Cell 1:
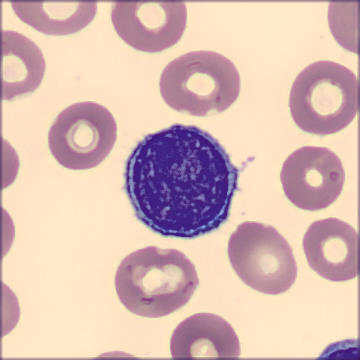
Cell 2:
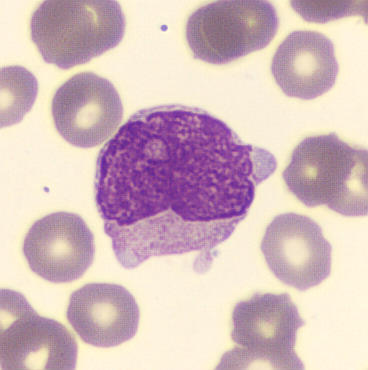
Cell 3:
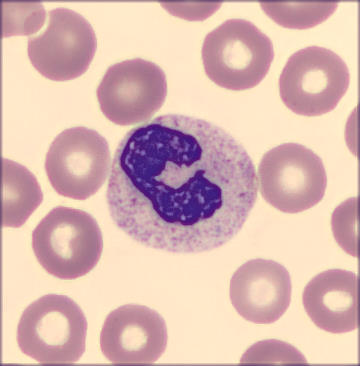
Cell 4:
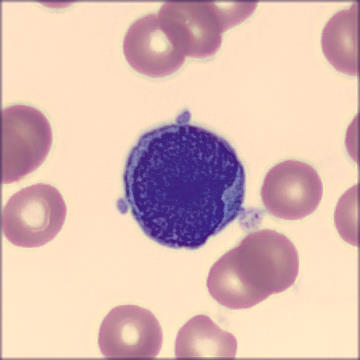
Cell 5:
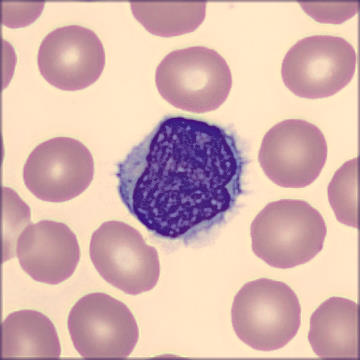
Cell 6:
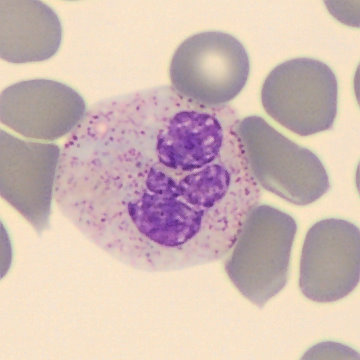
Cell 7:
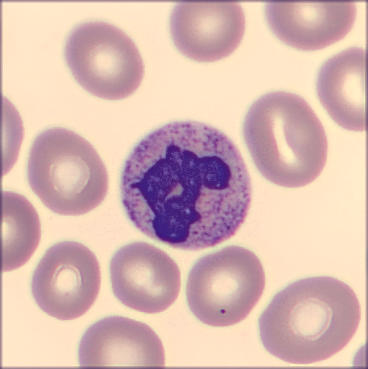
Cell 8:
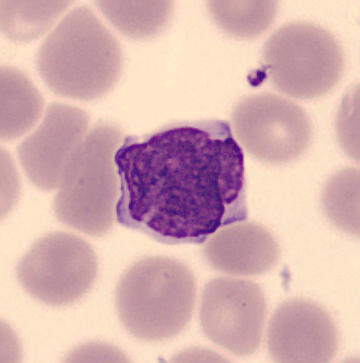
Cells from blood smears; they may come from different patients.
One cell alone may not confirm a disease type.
Cell 1: lymphocyte
Cell 2: acute promyelocytic leukemia (AML-M3) cell
Cell 3: neutrophil
Cell 4: acute promyelocytic leukemia (AML-M3) cell
Cell 5: chronic lymphocytic leukemia cell
Cell 6: neutrophil
Cell 7: neutrophil
Cell 8: Sézary cell